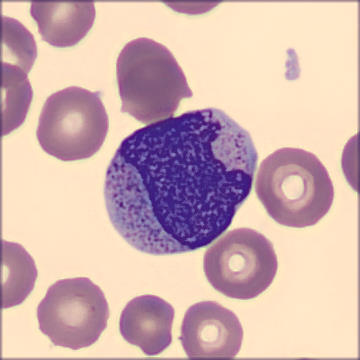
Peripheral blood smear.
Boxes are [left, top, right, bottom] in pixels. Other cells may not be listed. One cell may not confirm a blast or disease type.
Acute promyelocytic leukemia (AML-M3) cell: [102, 108, 257, 257]